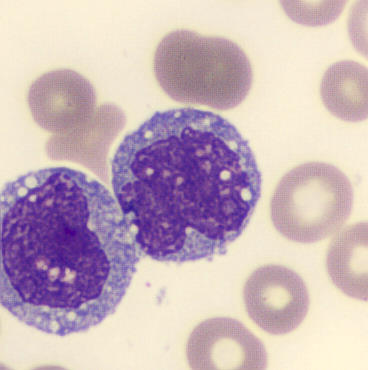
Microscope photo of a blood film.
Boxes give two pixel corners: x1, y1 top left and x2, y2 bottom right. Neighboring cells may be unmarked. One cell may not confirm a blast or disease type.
x1=0 y1=163 x2=140 y2=337: monocyte
x1=109 y1=106 x2=264 y2=266: monocyte